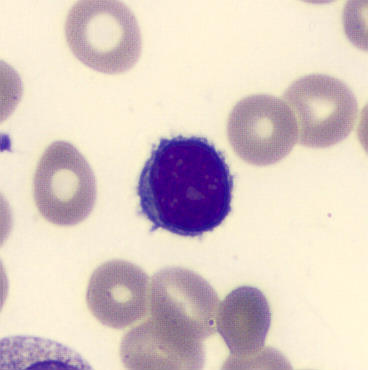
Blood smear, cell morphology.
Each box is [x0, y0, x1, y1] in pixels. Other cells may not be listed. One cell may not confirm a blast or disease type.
Lymphocyte: [134, 130, 236, 239]